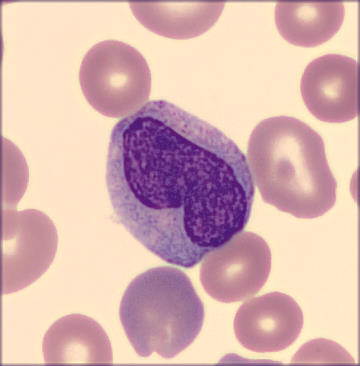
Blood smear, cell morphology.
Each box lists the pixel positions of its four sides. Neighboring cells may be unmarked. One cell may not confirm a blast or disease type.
Metamyelocyte: left=101, top=99, right=254, bottom=268